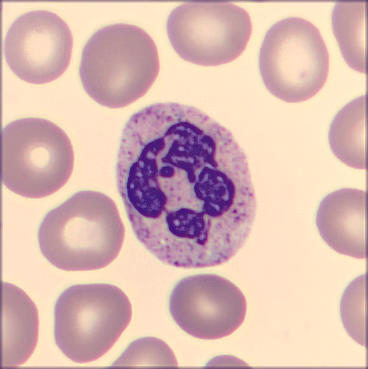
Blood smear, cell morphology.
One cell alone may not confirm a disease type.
Neutrophil.